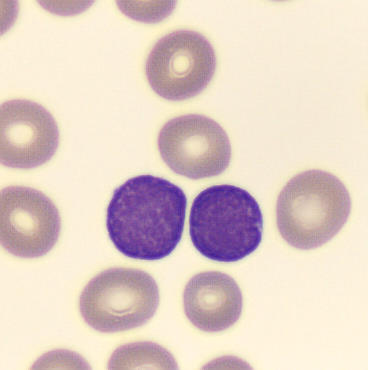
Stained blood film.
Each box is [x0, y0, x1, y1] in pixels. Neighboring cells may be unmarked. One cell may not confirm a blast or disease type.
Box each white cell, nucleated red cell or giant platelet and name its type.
Follicular lymphoma cell: [103, 171, 186, 259]
Follicular lymphoma cell: [187, 181, 264, 262]